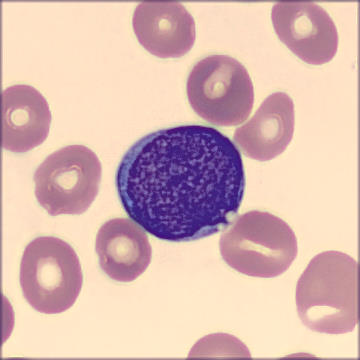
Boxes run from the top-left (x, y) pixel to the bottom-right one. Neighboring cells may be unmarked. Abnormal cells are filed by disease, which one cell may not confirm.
Microscope photo of a blood film.
(114, 121) to (247, 243): lymphoblast